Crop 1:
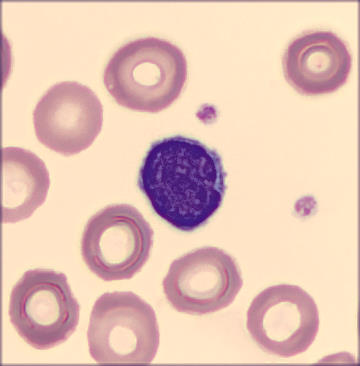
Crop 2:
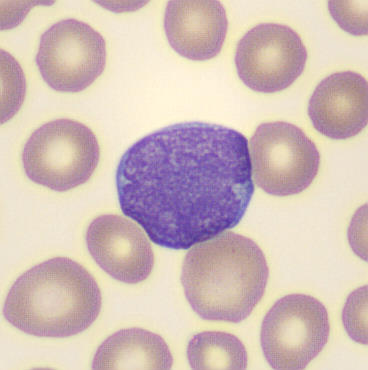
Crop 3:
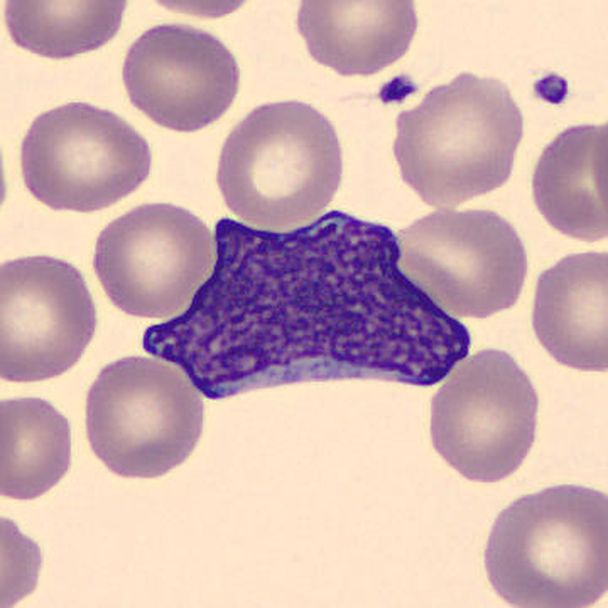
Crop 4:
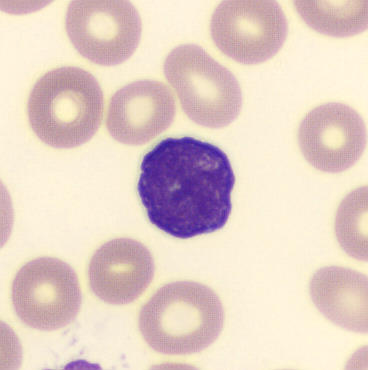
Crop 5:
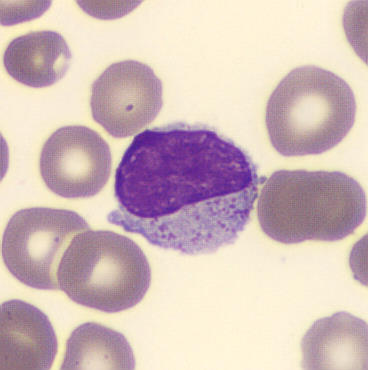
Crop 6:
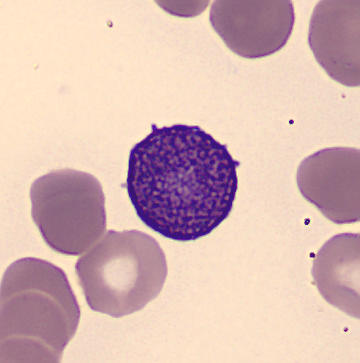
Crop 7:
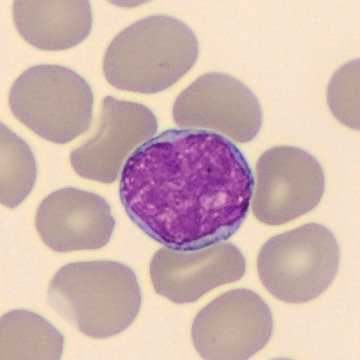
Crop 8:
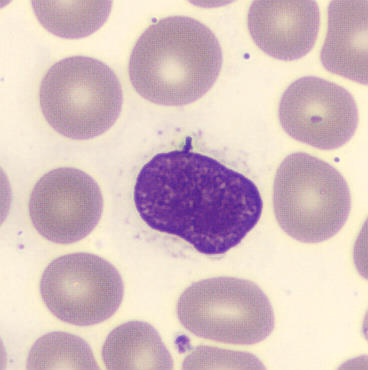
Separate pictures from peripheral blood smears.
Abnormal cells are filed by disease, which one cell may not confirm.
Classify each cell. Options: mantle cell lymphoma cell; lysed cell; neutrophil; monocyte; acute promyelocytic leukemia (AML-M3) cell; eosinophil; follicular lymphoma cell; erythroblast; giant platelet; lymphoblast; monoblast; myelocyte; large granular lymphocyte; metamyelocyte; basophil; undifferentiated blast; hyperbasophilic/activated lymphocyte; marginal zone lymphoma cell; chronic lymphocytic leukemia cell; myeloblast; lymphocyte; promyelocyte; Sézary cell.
Crop 1: lymphocyte
Crop 2: undifferentiated blast
Crop 3: myeloblast
Crop 4: mantle cell lymphoma cell
Crop 5: large granular lymphocyte
Crop 6: monoblast
Crop 7: chronic lymphocytic leukemia cell
Crop 8: lysed cell